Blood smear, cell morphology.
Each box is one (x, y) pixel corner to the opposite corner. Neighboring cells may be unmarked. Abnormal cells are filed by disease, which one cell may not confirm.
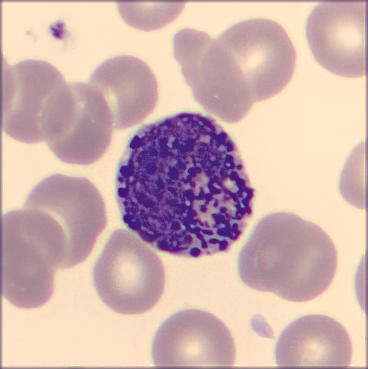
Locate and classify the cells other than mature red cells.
Basophil: (113, 111) to (255, 259)